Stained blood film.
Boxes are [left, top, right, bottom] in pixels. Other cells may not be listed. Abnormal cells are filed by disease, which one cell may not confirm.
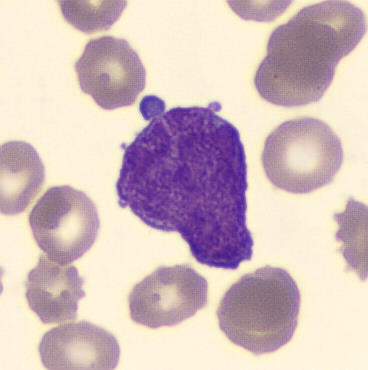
Acute promyelocytic leukemia (AML-M3) cell: [114, 100, 256, 271]